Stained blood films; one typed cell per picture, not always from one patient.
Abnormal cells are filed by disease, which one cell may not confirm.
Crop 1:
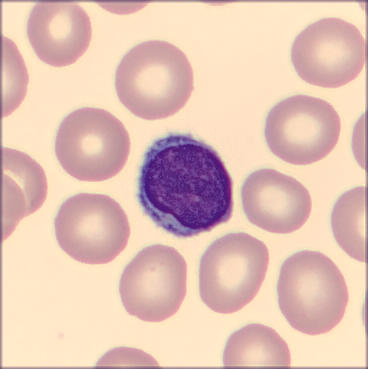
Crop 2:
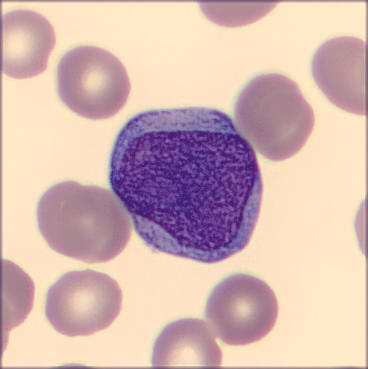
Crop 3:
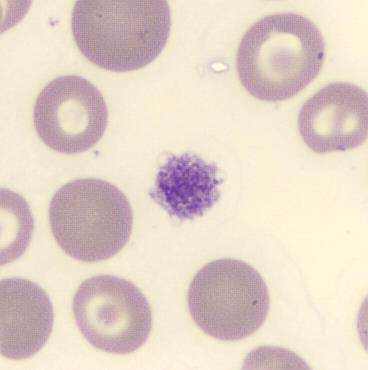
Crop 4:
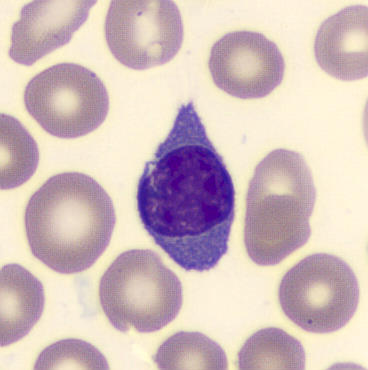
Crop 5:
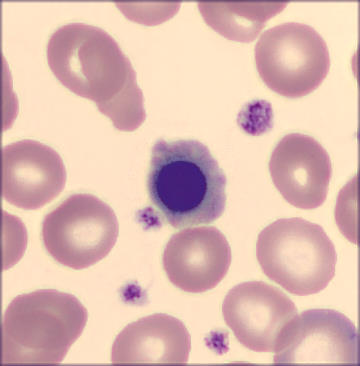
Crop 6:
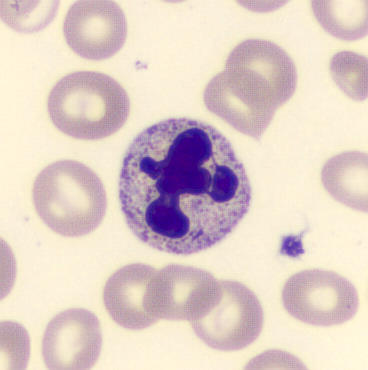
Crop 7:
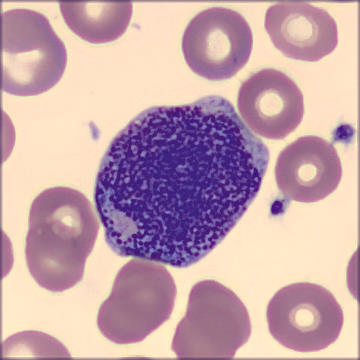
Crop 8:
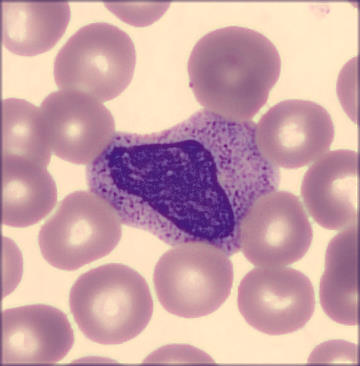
Crop 1: lymphocyte
Crop 2: myeloblast
Crop 3: giant platelet
Crop 4: hyperbasophilic/activated lymphocyte
Crop 5: erythroblast
Crop 6: neutrophil
Crop 7: promyelocyte
Crop 8: metamyelocyte